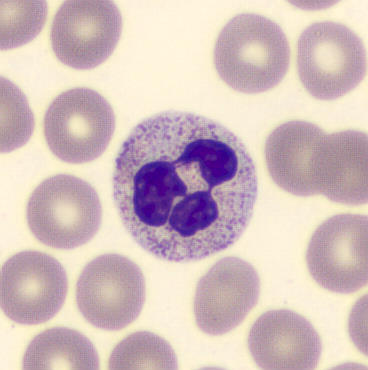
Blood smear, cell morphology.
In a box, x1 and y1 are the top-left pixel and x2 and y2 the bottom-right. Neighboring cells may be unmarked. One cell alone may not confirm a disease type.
x1=110 y1=109 x2=260 y2=265: neutrophil